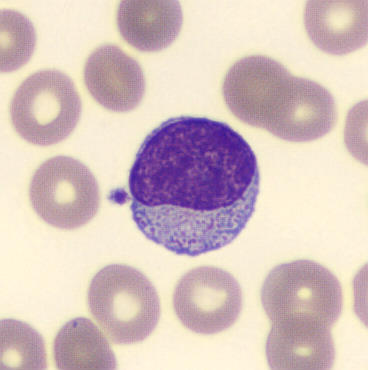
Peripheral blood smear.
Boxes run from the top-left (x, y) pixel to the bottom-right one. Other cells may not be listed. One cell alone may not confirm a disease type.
Large granular lymphocyte: (125, 112) to (263, 260)